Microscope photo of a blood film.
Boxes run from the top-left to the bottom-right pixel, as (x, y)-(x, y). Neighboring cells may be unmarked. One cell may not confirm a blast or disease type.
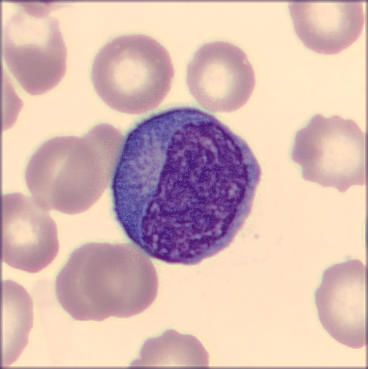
Hyperbasophilic/activated lymphocyte: (108, 106)-(261, 266)